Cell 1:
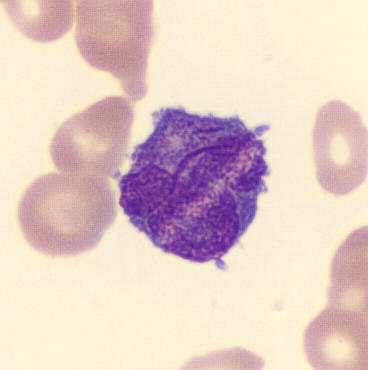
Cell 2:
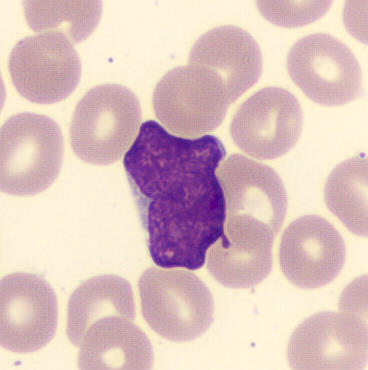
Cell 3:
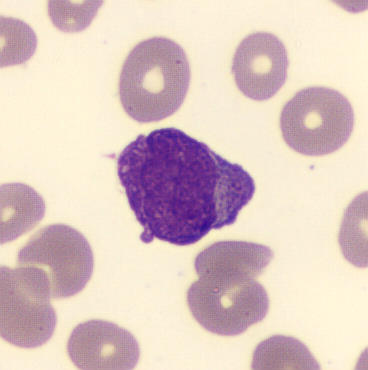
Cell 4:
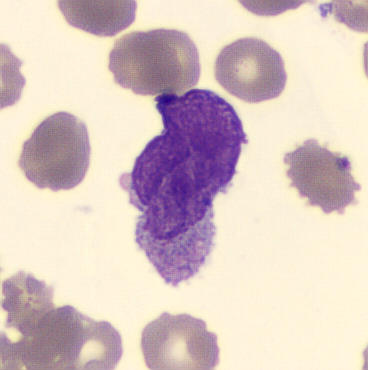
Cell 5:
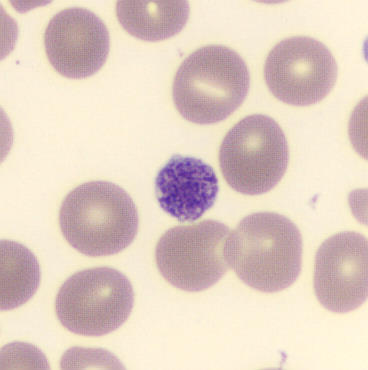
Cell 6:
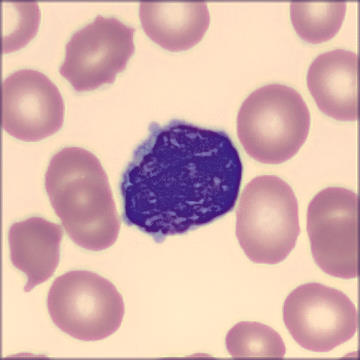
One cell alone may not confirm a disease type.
Stained blood films; one typed cell per picture, not always from one patient.
Cell 1: acute promyelocytic leukemia (AML-M3) cell
Cell 2: follicular lymphoma cell
Cell 3: acute promyelocytic leukemia (AML-M3) cell
Cell 4: acute promyelocytic leukemia (AML-M3) cell
Cell 5: giant platelet
Cell 6: undifferentiated blast